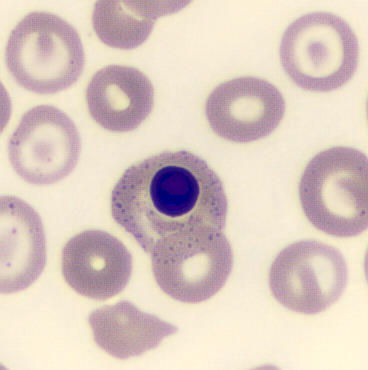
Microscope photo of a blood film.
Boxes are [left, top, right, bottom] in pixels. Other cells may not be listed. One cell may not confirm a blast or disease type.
Erythroblast: [110, 146, 229, 257]